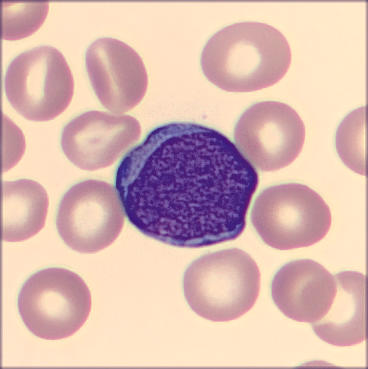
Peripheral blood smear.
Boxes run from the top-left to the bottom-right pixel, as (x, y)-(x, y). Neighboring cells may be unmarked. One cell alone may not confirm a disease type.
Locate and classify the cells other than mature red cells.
Myeloblast: (113, 119)-(259, 250)